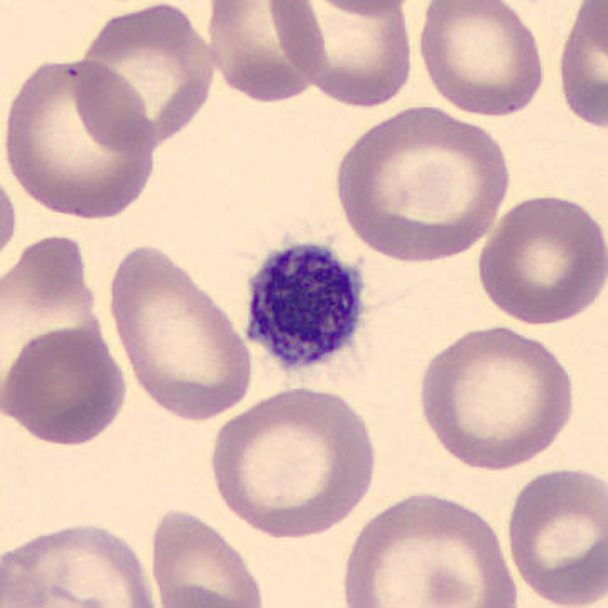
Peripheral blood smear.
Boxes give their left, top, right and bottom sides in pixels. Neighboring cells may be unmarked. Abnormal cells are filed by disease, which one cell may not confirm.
left=238, top=228, right=382, bottom=380: giant platelet